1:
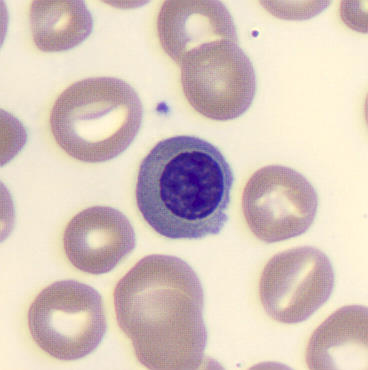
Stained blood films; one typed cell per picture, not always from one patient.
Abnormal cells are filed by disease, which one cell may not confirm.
Erythroblast.
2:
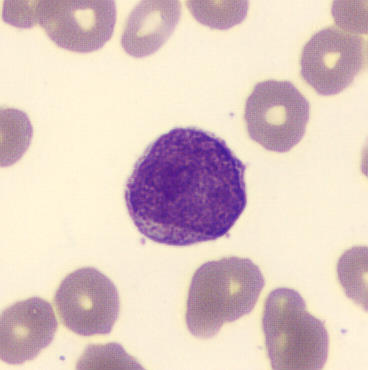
Acute promyelocytic leukemia (AML-M3) cell.
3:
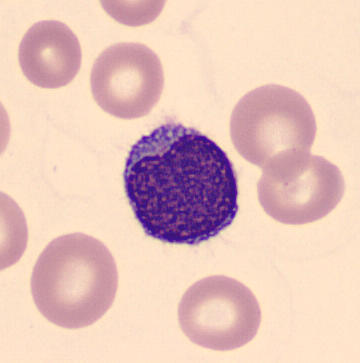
Marginal zone lymphoma cell.
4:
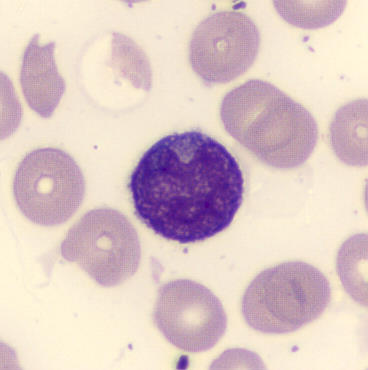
Lymphoblast.